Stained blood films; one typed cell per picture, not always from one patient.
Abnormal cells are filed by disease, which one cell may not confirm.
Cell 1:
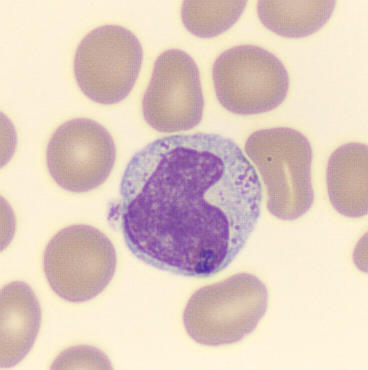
Large granular lymphocyte.
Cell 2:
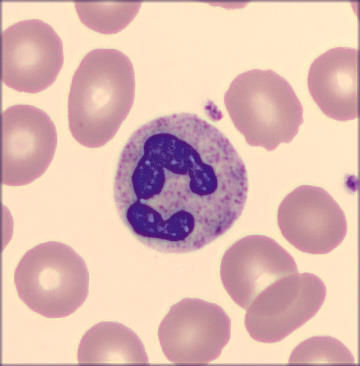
Neutrophil.